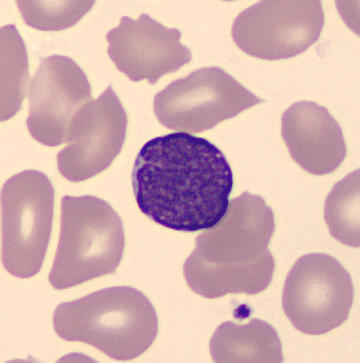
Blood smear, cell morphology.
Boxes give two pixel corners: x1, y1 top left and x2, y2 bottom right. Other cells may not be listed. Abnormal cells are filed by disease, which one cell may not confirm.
Follicular lymphoma cell: x1=129 y1=130 x2=234 y2=233